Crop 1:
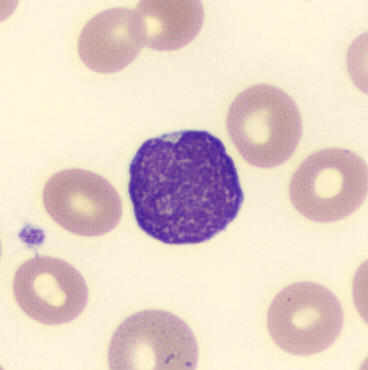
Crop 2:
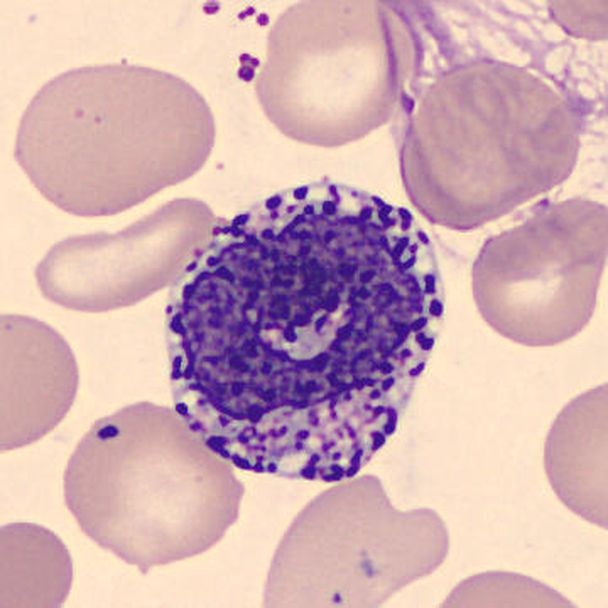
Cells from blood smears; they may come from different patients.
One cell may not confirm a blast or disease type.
Crop 1: mantle cell lymphoma cell
Crop 2: basophil